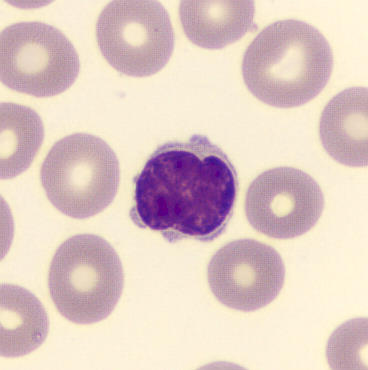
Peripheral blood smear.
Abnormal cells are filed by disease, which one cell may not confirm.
This is a Sézary cell.